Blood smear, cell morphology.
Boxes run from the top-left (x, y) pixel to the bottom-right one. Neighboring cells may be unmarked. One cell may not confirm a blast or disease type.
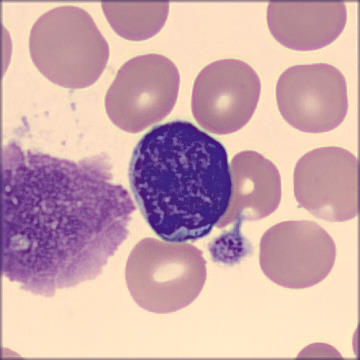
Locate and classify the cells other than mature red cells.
Lysed cell: (0, 147) to (138, 284)
Chronic lymphocytic leukemia cell: (127, 119) to (235, 243)